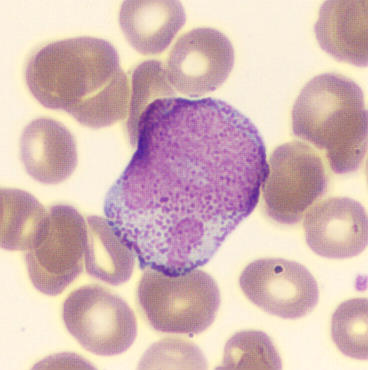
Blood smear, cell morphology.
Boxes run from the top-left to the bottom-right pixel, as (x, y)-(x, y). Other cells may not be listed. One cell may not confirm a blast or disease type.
(101, 95)-(270, 279): acute promyelocytic leukemia (AML-M3) cell